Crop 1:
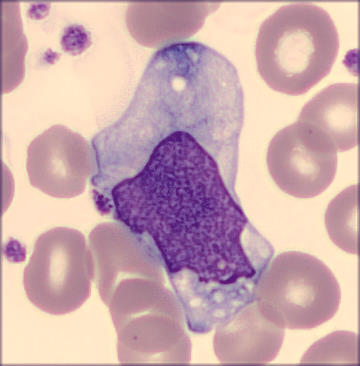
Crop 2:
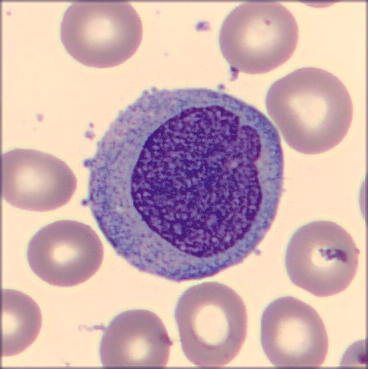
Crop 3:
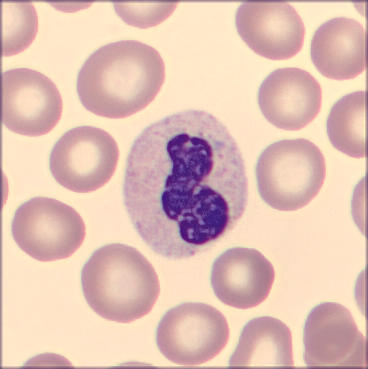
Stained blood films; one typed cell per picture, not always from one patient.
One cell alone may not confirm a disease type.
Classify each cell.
Crop 1: monocyte
Crop 2: monoblast
Crop 3: neutrophil